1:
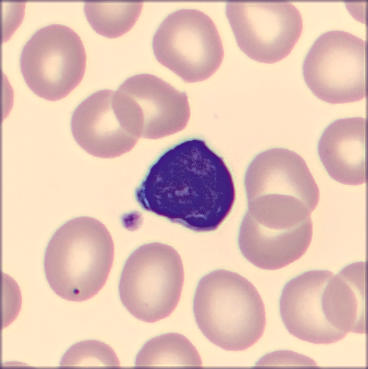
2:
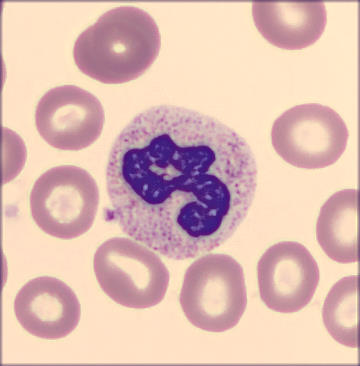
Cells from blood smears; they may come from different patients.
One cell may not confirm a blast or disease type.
1: Sézary cell
2: neutrophil